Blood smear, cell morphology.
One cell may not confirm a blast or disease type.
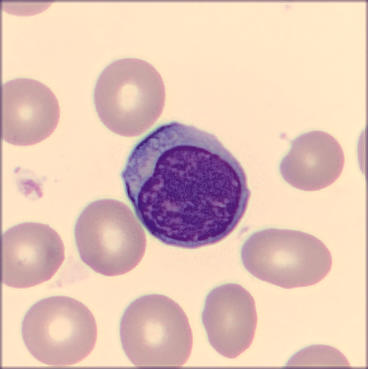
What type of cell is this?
This is a lymphoblast.